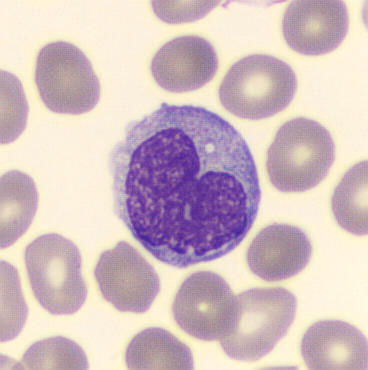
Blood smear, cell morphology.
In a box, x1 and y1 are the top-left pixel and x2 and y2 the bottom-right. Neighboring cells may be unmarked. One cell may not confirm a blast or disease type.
Monocyte: x1=107 y1=101 x2=264 y2=270